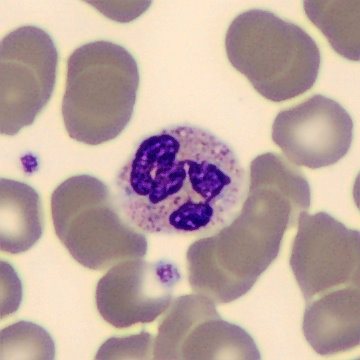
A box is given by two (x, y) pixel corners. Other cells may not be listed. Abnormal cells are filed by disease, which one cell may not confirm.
Stained blood film.
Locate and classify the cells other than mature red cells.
Neutrophil: (116, 119)-(246, 236)